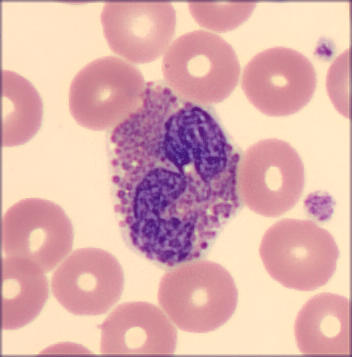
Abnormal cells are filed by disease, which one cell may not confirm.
Stained blood film.
The cell is an eosinophil.